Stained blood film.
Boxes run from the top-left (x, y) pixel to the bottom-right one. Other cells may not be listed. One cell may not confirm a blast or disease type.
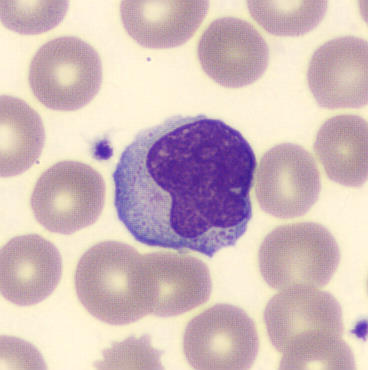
(112, 112) to (259, 259): hyperbasophilic/activated lymphocyte